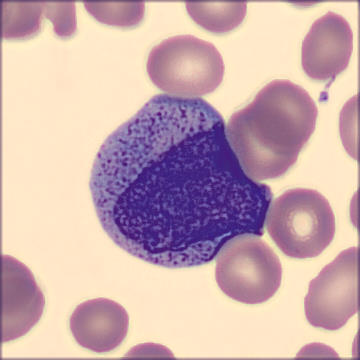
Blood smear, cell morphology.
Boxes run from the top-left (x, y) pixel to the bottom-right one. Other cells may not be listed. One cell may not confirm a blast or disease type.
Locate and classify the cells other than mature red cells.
Acute promyelocytic leukemia (AML-M3) cell: (86, 93) to (272, 270)